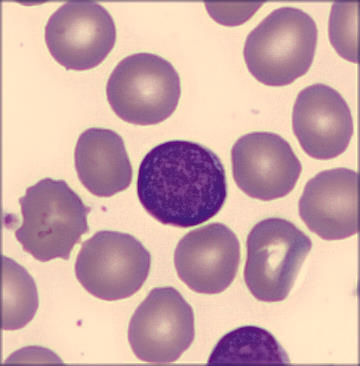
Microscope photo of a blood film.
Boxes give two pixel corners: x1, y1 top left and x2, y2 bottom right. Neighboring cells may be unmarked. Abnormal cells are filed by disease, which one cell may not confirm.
x1=135 y1=137 x2=227 y2=227: follicular lymphoma cell